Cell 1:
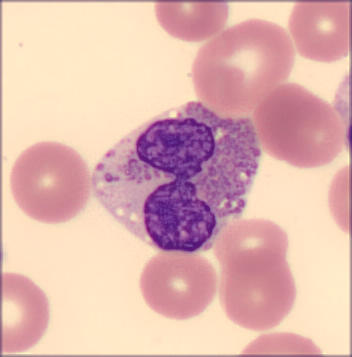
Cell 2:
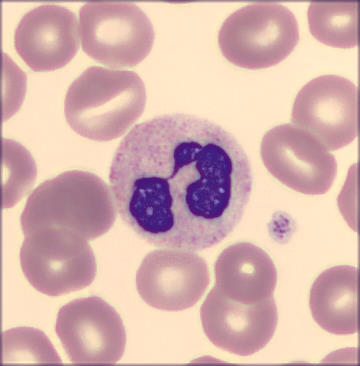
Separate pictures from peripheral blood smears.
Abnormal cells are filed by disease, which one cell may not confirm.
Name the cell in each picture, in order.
Cell 1: eosinophil
Cell 2: neutrophil